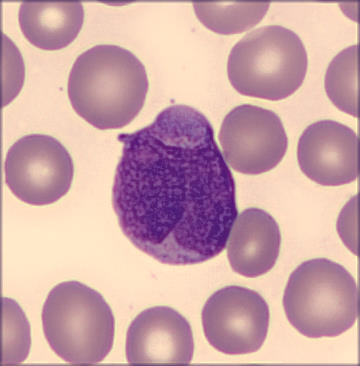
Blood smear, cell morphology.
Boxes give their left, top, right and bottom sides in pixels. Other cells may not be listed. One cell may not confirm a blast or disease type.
Acute promyelocytic leukemia (AML-M3) cell: left=109, top=104, right=239, bottom=266